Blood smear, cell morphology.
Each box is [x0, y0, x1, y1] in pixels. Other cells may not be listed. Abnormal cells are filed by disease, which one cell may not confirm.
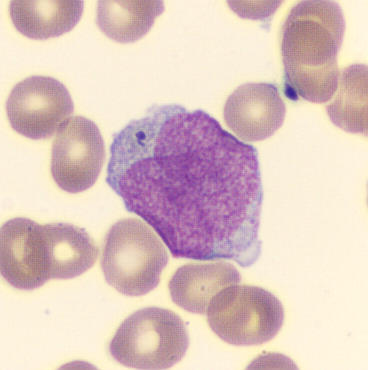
[103, 99, 268, 263]: acute promyelocytic leukemia (AML-M3) cell